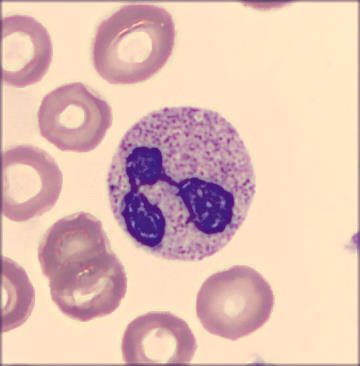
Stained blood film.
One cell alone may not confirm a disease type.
Classified as a neutrophil.